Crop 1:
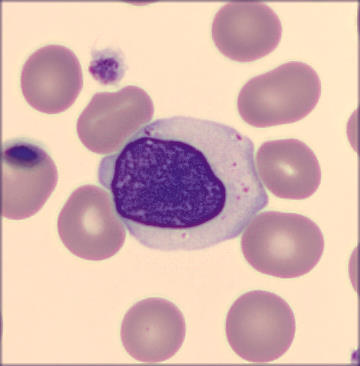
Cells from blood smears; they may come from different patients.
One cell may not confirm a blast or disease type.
Large granular lymphocyte.
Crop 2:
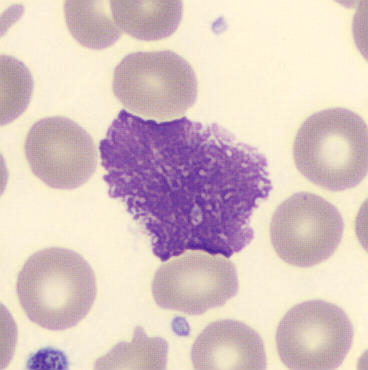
Lysed cell.
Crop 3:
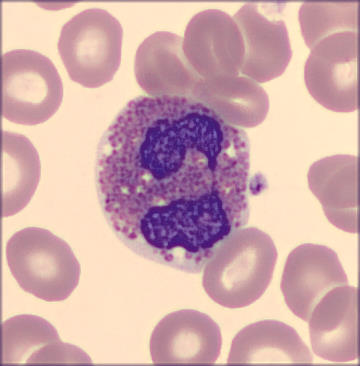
Eosinophil.
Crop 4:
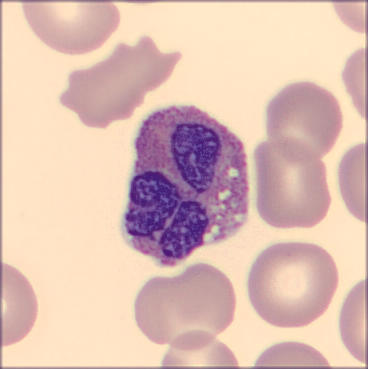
Eosinophil.